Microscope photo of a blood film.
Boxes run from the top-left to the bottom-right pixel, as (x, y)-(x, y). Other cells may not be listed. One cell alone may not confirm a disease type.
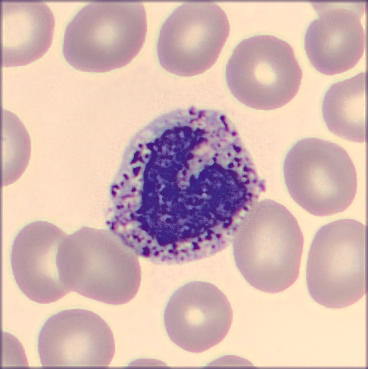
(103, 105)-(259, 266): basophil